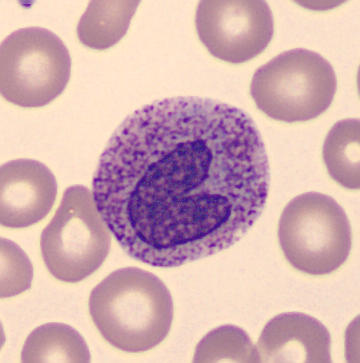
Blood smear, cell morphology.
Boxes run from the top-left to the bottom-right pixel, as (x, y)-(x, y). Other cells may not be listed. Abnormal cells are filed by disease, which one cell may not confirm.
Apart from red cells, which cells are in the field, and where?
Metamyelocyte: (88, 92)-(272, 271)